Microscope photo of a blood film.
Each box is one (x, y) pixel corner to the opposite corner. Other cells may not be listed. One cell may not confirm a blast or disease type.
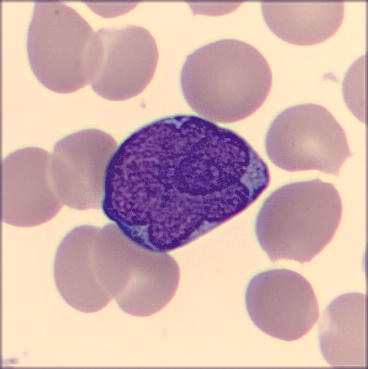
Myeloblast: (100, 112) to (268, 251)